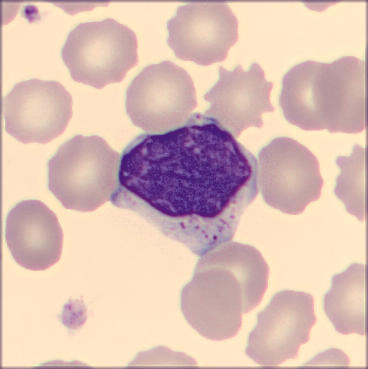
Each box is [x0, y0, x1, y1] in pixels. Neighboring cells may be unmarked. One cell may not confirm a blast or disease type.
Microscope photo of a blood film.
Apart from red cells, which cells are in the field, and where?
Large granular lymphocyte: [109, 112, 258, 256]